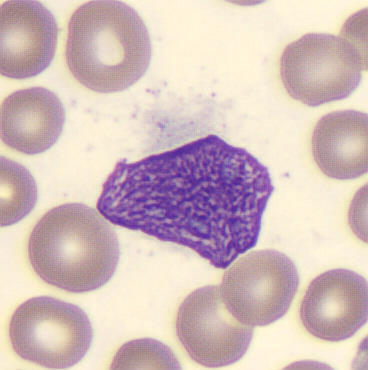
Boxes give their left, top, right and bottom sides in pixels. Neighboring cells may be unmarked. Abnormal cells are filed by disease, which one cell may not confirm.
Blood smear, cell morphology.
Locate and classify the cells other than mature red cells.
Lysed cell: left=96, top=121, right=272, bottom=270